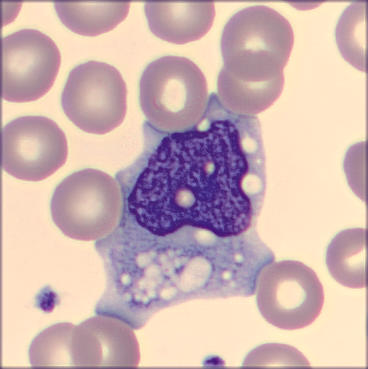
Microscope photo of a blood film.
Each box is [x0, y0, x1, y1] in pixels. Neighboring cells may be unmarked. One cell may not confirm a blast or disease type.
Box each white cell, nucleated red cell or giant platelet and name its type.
Monocyte: [95, 93, 272, 320]